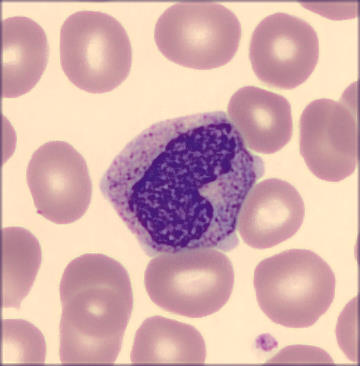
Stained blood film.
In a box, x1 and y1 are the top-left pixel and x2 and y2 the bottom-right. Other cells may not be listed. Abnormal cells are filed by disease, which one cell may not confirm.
x1=98 y1=110 x2=258 y2=259: metamyelocyte